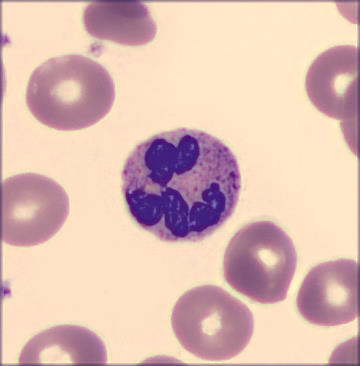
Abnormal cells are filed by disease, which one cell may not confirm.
Stained blood film.
Cell type: neutrophil.